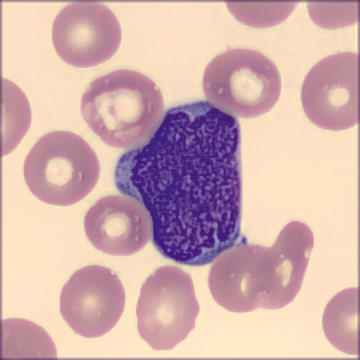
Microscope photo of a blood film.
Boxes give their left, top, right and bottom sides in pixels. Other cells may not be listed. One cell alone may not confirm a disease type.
Undifferentiated blast: left=113, top=100, right=246, bottom=265